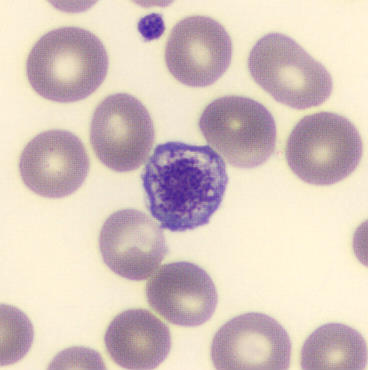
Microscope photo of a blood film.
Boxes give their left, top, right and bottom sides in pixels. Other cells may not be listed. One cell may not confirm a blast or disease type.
left=140, top=138, right=230, bottom=232: giant platelet